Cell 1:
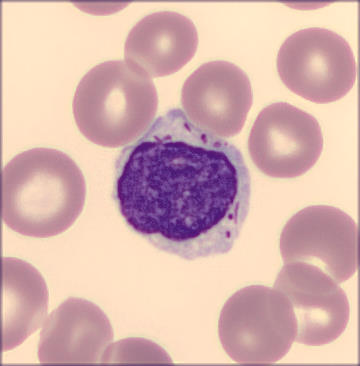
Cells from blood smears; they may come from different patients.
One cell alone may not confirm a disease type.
Large granular lymphocyte.
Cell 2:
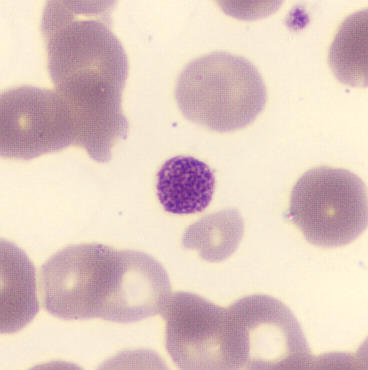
Giant platelet.